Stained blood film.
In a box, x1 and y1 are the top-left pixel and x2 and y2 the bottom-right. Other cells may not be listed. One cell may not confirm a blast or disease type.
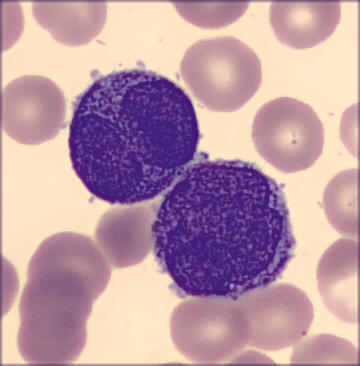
x1=65 y1=65 x2=201 y2=206: acute promyelocytic leukemia (AML-M3) cell
x1=150 y1=157 x2=295 y2=298: acute promyelocytic leukemia (AML-M3) cell